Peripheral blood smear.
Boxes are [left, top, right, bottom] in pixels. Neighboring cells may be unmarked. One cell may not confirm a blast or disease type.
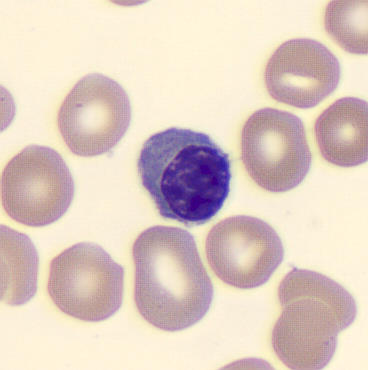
Erythroblast: [135, 123, 234, 225]